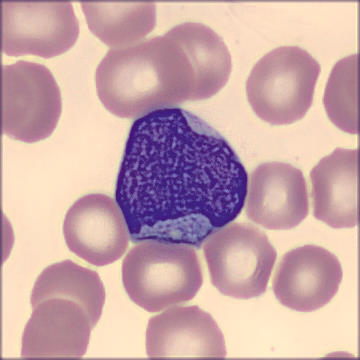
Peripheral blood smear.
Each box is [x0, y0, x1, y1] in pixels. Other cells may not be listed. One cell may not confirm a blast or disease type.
Myeloblast: [114, 102, 249, 250]